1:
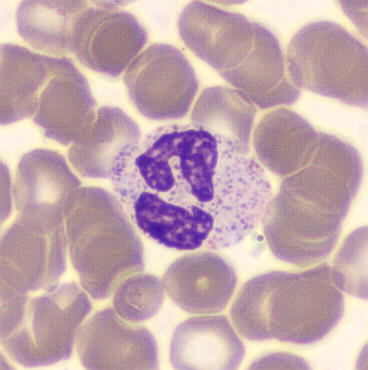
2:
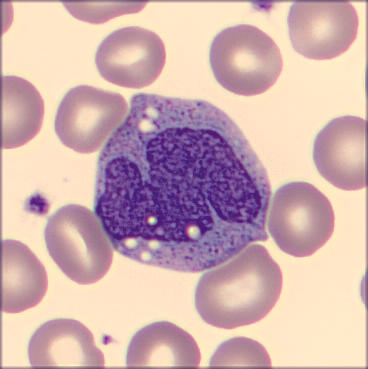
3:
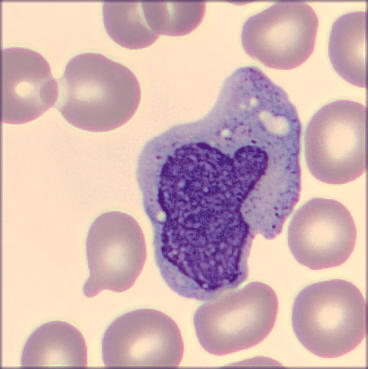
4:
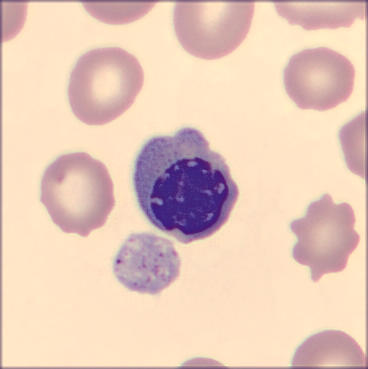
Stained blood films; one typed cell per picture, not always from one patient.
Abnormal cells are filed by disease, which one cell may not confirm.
1: neutrophil
2: monocyte
3: monocyte
4: erythroblast